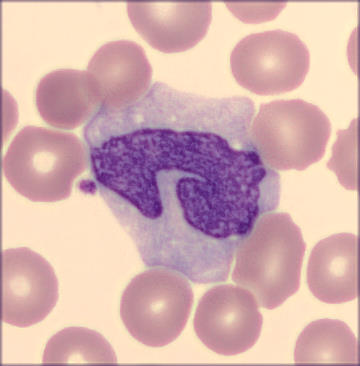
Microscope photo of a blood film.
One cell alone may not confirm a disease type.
Monocyte.